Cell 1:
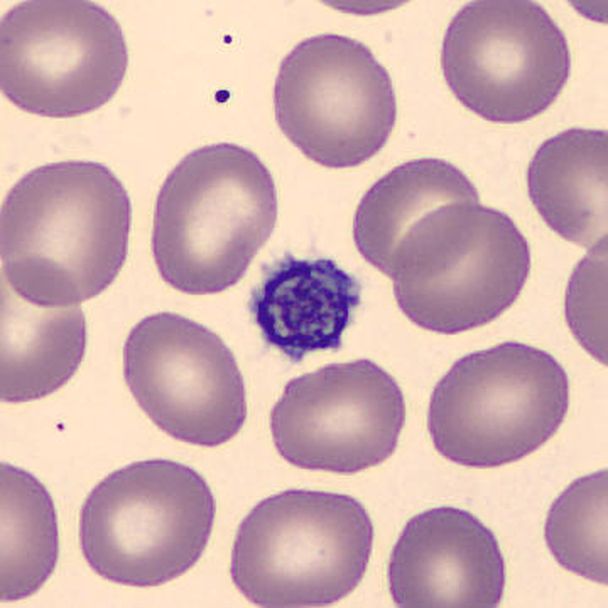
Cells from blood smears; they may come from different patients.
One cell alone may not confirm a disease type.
Giant platelet.
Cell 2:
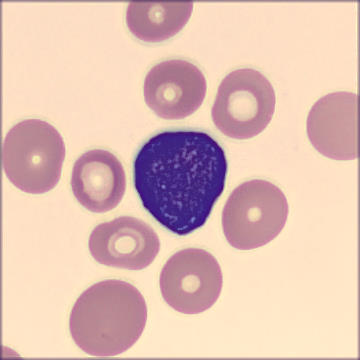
Lymphoblast.
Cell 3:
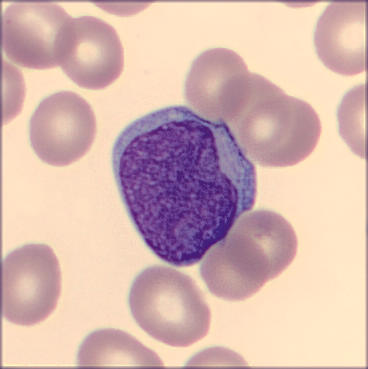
Myeloblast.
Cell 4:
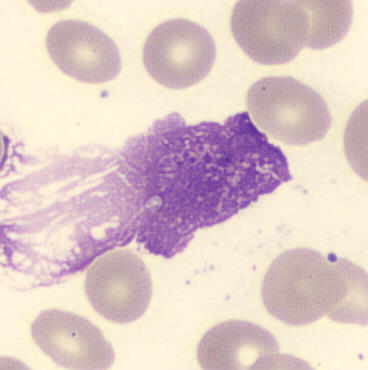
Lysed cell.